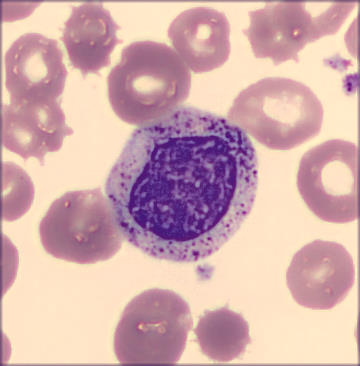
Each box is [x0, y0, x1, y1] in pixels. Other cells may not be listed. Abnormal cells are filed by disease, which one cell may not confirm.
Stained blood film.
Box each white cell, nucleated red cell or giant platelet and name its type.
Myelocyte: [104, 106, 259, 265]